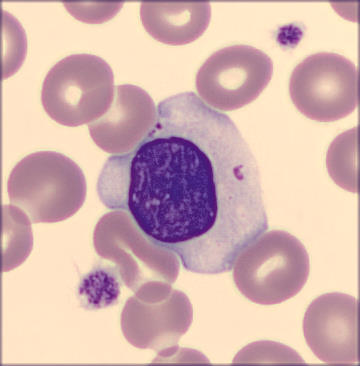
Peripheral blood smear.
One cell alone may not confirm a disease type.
Large granular lymphocyte.